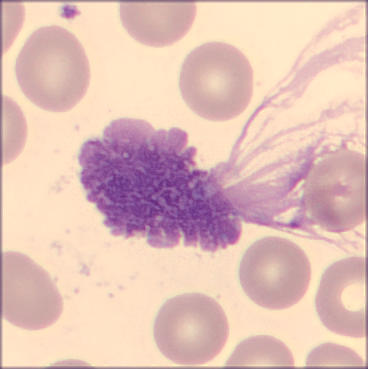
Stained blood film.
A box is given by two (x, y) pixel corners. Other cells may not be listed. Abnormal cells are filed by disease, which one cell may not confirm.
Lysed cell: (76, 118)-(239, 252)